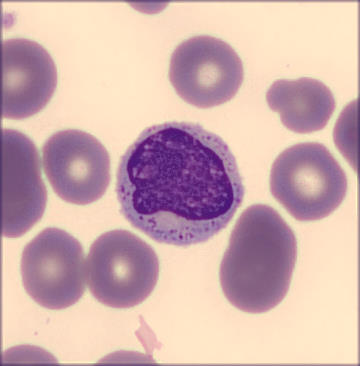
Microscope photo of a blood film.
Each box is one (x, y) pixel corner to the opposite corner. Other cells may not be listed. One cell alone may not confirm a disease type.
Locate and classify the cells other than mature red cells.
Large granular lymphocyte: (114, 120) to (245, 247)